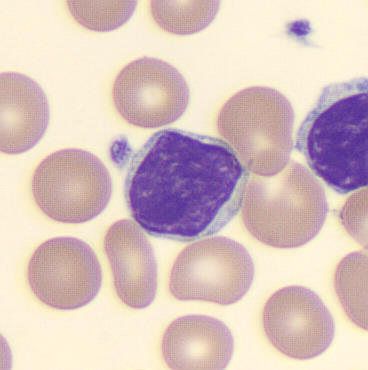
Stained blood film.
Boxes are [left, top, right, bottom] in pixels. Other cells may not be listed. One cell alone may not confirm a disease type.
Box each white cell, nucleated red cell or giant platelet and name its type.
Chronic lymphocytic leukemia cell: [126, 126, 244, 241]
Chronic lymphocytic leukemia cell: [297, 73, 367, 193]